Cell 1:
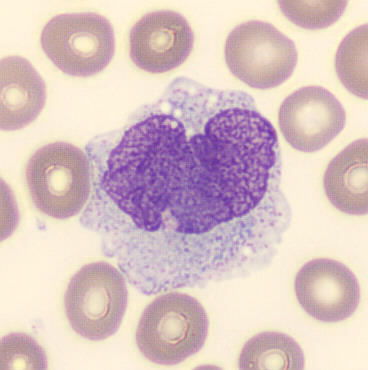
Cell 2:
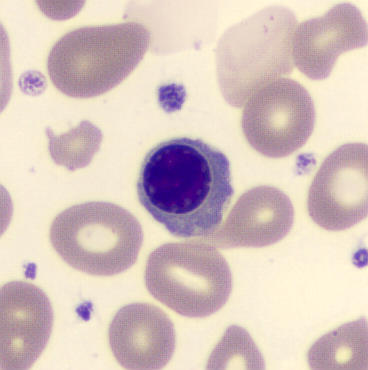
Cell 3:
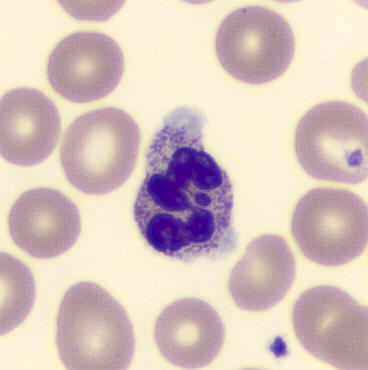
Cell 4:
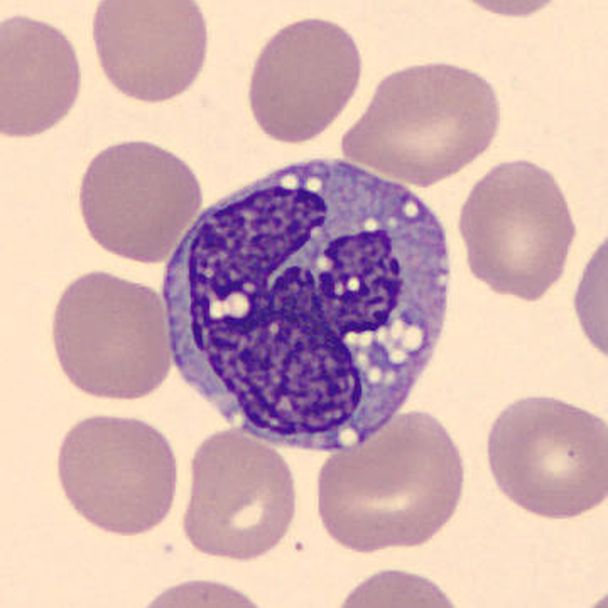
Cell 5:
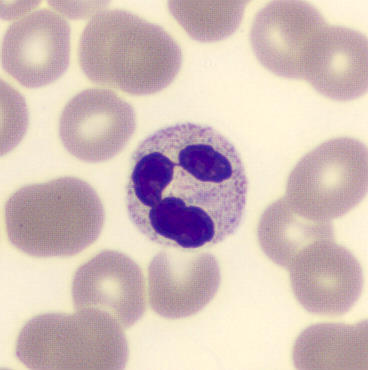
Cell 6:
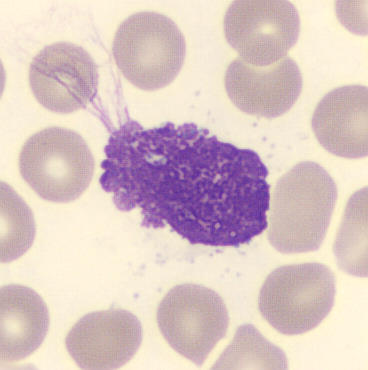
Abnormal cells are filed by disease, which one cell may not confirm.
Separate pictures from peripheral blood smears.
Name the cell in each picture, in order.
Cell 1: monoblast
Cell 2: erythroblast
Cell 3: neutrophil
Cell 4: monoblast
Cell 5: neutrophil
Cell 6: lysed cell